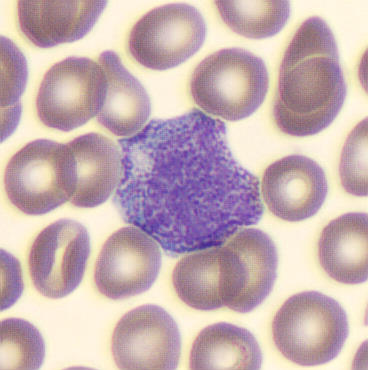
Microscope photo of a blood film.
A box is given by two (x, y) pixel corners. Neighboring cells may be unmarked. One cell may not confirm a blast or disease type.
(111, 105)-(264, 258): promyelocyte